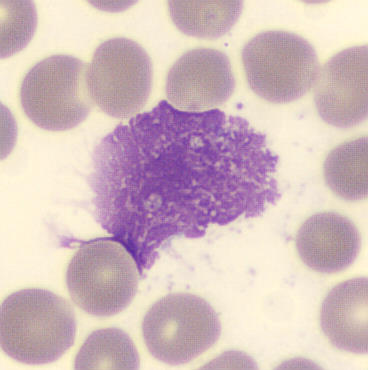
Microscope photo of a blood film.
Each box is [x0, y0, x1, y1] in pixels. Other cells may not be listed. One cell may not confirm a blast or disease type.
Lysed cell: [86, 97, 283, 276]